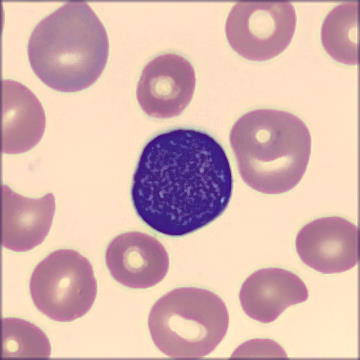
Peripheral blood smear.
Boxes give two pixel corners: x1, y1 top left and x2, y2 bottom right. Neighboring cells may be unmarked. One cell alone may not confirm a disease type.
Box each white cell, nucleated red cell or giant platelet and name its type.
Lymphoblast: x1=129 y1=124 x2=234 y2=236